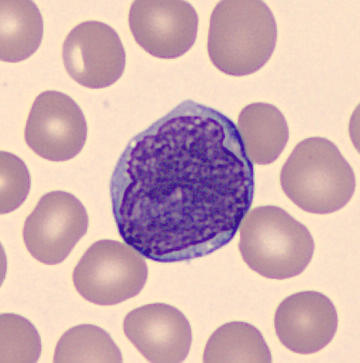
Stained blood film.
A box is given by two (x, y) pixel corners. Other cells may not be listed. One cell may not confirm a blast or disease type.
(108, 100)-(256, 264): lymphoblast